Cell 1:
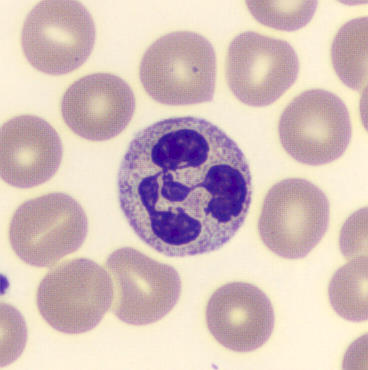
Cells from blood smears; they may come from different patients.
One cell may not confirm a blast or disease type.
Neutrophil.
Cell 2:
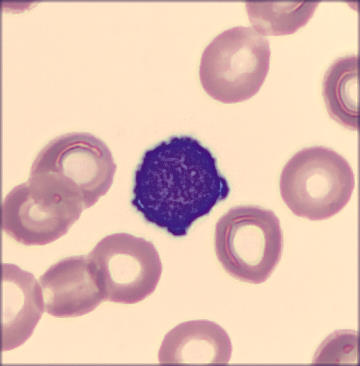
Lymphocyte.
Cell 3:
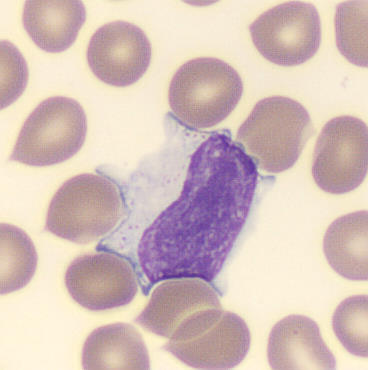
Hyperbasophilic/activated lymphocyte.
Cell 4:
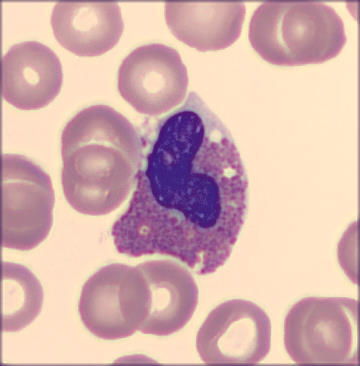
Eosinophil.
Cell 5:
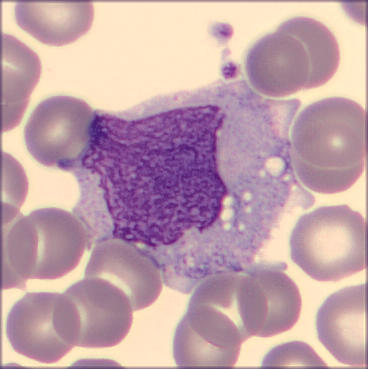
Monocyte.
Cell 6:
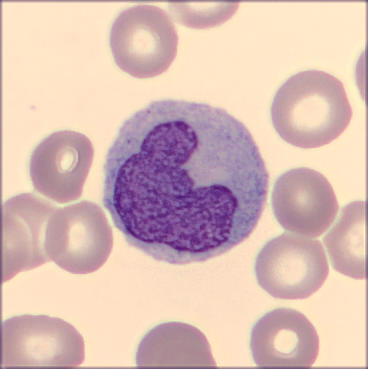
Monocyte.